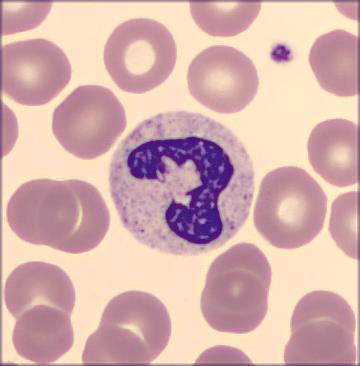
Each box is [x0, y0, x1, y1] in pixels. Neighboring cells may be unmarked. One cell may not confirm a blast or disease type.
Microscope photo of a blood film.
[108, 108, 254, 256]: neutrophil